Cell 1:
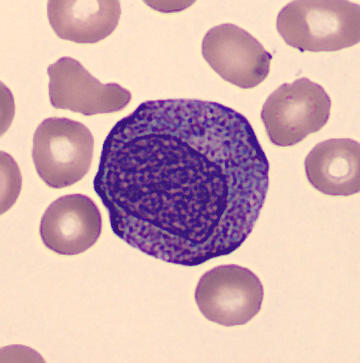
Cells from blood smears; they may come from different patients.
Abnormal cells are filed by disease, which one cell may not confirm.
Promyelocyte.
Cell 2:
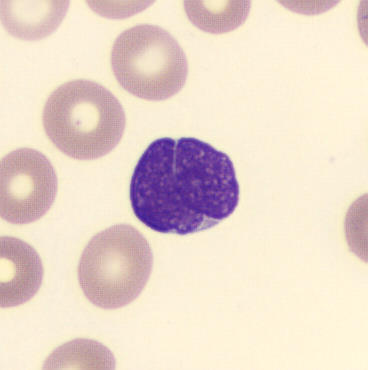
Mantle cell lymphoma cell.
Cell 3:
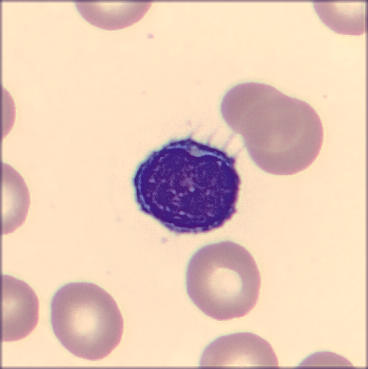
Chronic lymphocytic leukemia cell.
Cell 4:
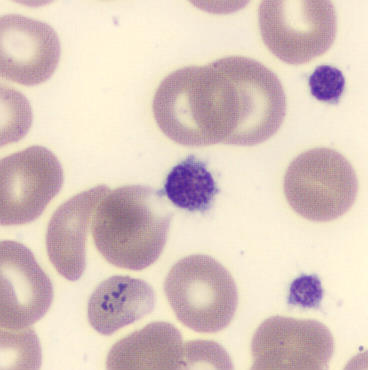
Giant platelet.